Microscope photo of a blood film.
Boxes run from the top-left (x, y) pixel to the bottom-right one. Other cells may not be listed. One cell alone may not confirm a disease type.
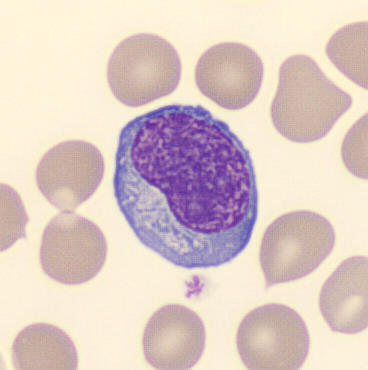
(109, 101) to (262, 271): hyperbasophilic/activated lymphocyte